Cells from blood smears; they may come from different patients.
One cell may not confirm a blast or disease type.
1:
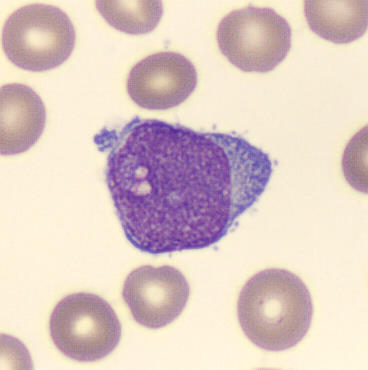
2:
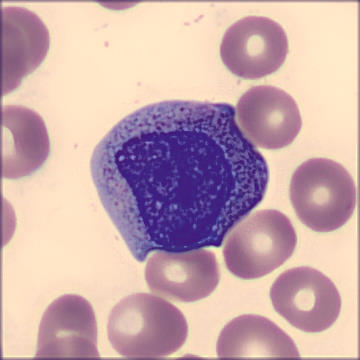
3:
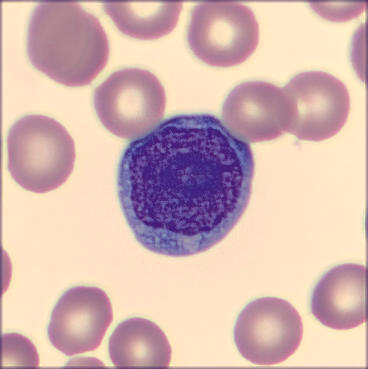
1: undifferentiated blast
2: acute promyelocytic leukemia (AML-M3) cell
3: lymphoblast